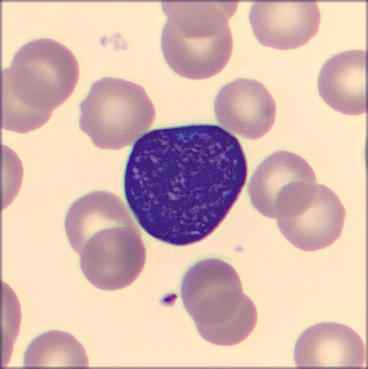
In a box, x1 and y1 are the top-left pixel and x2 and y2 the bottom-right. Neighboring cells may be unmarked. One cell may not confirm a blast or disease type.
Peripheral blood smear.
Lymphoblast: x1=121 y1=121 x2=249 y2=246